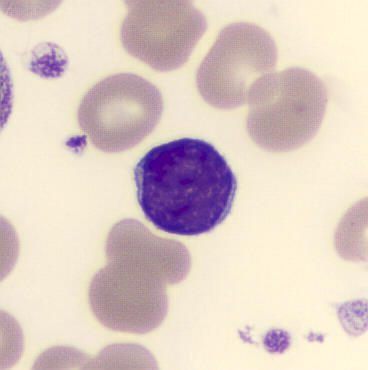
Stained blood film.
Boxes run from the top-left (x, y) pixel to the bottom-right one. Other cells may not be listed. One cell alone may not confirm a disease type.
(133, 134) to (239, 237): lymphocyte